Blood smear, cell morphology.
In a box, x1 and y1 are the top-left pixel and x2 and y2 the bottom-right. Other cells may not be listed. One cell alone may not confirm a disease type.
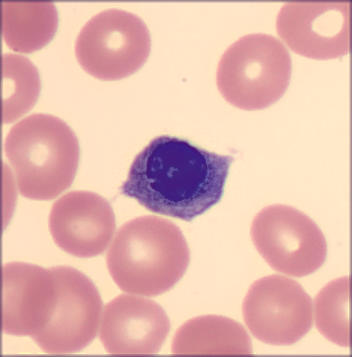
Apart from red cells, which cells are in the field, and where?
Erythroblast: x1=124 y1=133 x2=232 y2=221